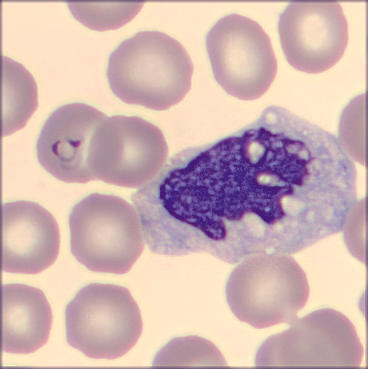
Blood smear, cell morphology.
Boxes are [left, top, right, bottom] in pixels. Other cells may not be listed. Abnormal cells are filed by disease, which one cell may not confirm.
[136, 105, 354, 266]: monocyte